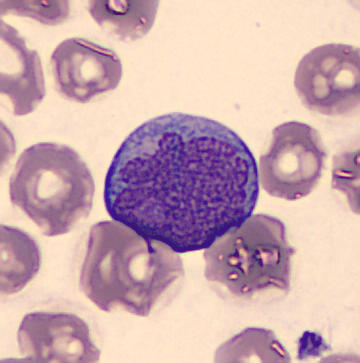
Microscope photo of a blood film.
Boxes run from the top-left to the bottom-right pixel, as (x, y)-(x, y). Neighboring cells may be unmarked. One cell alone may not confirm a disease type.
(102, 109)-(256, 247): myeloblast